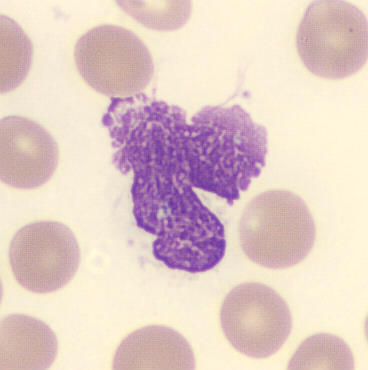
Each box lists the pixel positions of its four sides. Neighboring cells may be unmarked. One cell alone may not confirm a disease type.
Blood smear, cell morphology.
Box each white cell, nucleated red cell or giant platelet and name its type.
Lysed cell: left=98, top=92, right=265, bottom=282